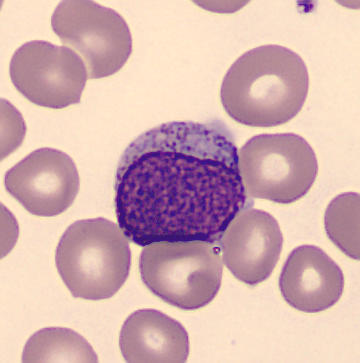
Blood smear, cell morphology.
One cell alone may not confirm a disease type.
Myelocyte.